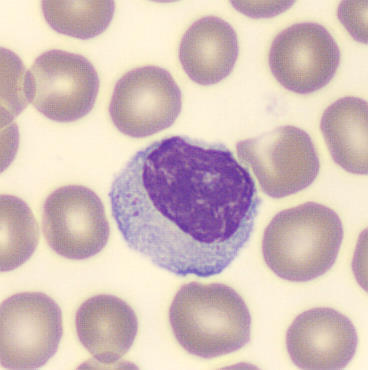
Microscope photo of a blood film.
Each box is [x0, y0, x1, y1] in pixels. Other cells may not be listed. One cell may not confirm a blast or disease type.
[106, 132, 262, 280]: large granular lymphocyte